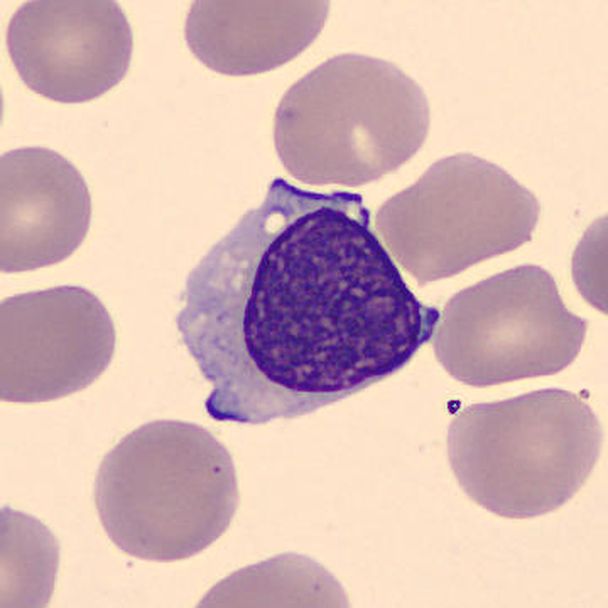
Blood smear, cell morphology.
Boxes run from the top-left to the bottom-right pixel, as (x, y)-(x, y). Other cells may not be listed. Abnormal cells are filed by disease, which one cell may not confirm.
Marginal zone lymphoma cell: (175, 175)-(424, 427)